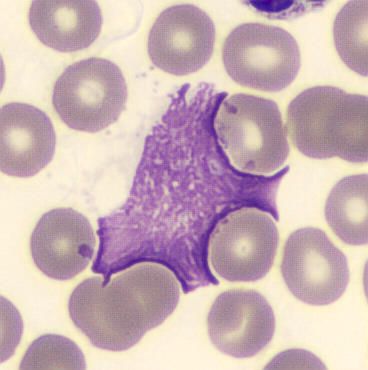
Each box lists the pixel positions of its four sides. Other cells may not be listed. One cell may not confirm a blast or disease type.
Stained blood film.
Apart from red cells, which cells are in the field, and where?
Lysed cell: left=94, top=88, right=280, bottom=294